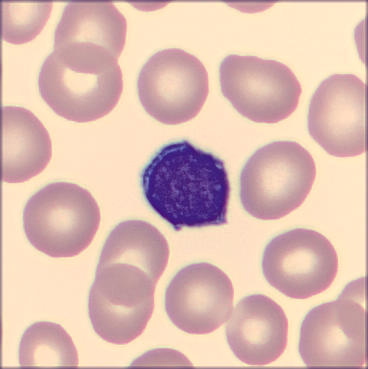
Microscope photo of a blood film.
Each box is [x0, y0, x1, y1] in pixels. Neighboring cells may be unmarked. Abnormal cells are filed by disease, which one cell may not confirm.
Lymphocyte: [138, 136, 231, 230]